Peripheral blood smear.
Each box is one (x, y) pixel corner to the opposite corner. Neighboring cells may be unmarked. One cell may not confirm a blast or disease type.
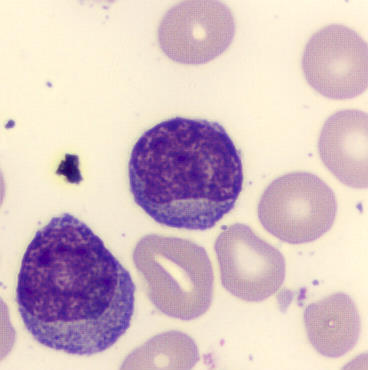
Lymphoblast: (14, 212) to (136, 358)
Lymphoblast: (126, 114) to (245, 232)